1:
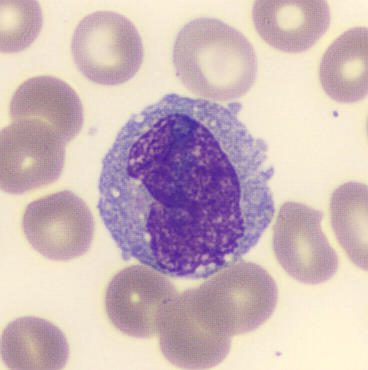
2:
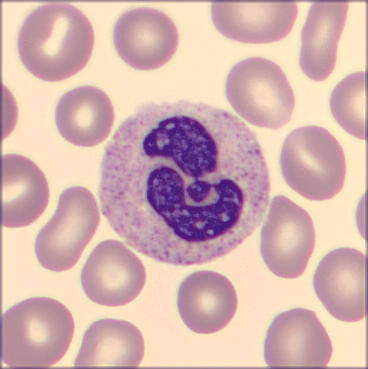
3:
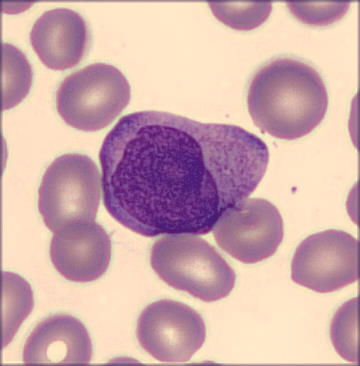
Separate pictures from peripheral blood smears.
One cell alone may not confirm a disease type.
1: monocyte
2: neutrophil
3: acute promyelocytic leukemia (AML-M3) cell